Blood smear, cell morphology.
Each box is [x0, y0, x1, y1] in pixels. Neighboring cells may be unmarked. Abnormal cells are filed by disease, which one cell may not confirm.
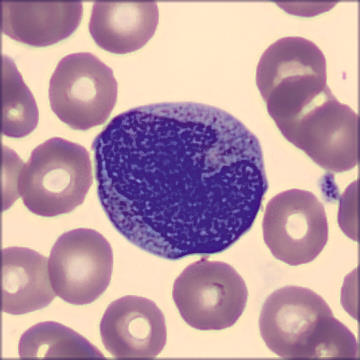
Acute promyelocytic leukemia (AML-M3) cell: [90, 98, 270, 262]